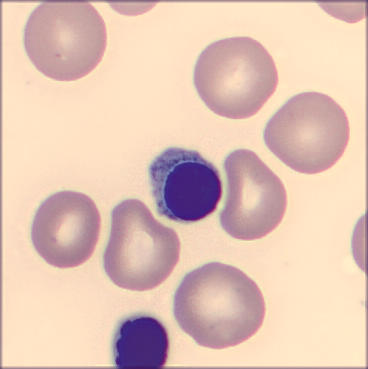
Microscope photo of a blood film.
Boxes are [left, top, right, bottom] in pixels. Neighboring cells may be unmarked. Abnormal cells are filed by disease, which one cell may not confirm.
Erythroblast: [146, 145, 222, 223]